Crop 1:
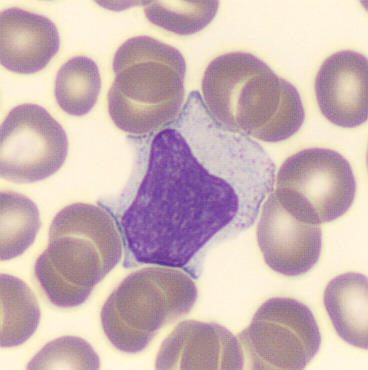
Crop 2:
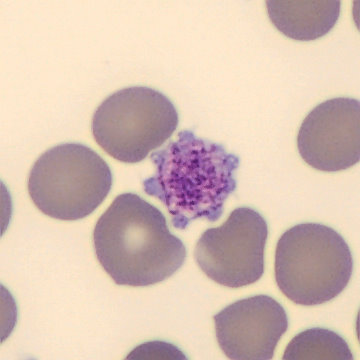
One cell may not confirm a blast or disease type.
Cells from blood smears; they may come from different patients.
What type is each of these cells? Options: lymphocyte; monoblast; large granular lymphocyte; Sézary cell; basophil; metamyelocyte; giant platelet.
Crop 1: large granular lymphocyte
Crop 2: giant platelet